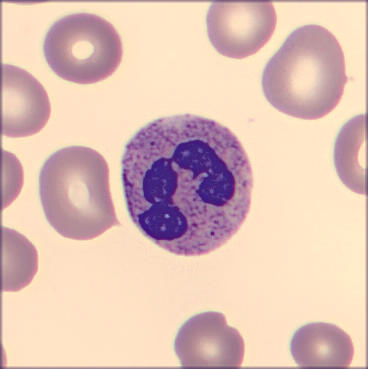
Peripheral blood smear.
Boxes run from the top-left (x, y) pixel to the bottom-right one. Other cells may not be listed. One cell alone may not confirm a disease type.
(119, 112) to (255, 259): neutrophil